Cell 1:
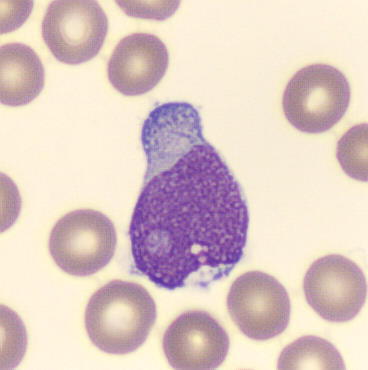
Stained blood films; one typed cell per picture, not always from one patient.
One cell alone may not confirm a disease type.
Undifferentiated blast.
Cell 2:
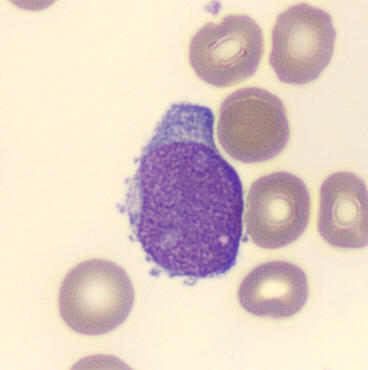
Undifferentiated blast.
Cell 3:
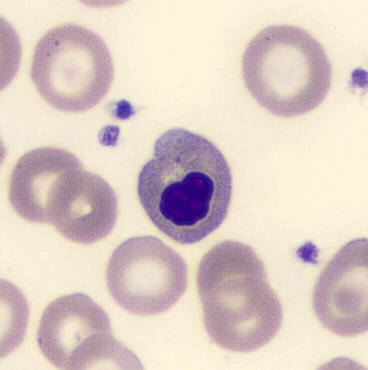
Erythroblast.
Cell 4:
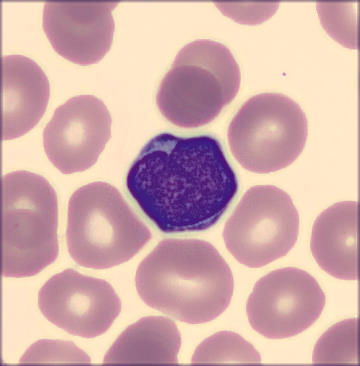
Follicular lymphoma cell.
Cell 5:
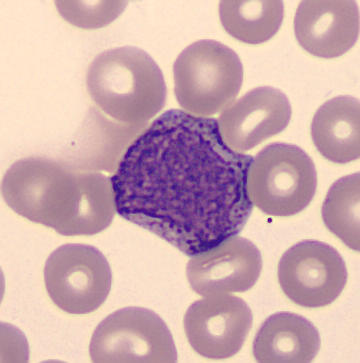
Myelocyte.
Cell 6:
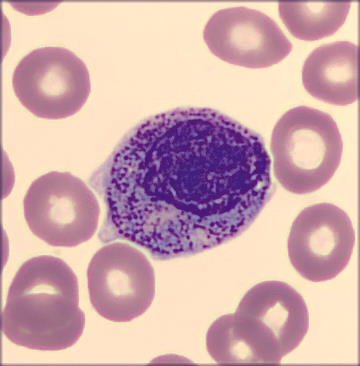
Myelocyte.